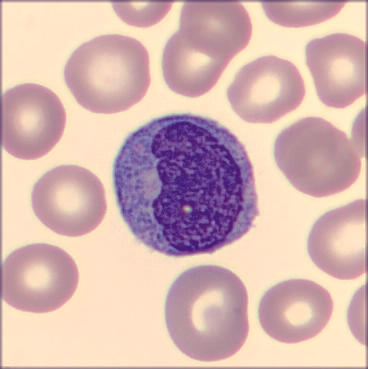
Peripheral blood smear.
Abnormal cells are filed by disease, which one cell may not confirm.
Monocyte.